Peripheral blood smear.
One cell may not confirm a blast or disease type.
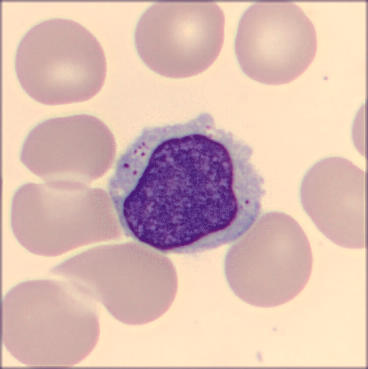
This is a large granular lymphocyte.